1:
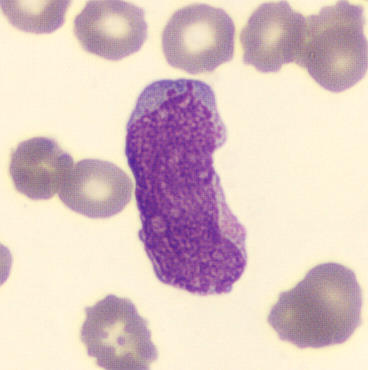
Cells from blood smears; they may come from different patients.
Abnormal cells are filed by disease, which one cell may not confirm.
Acute promyelocytic leukemia (AML-M3) cell.
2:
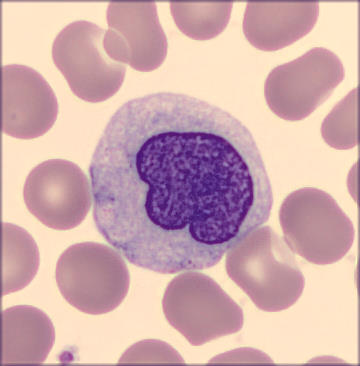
Monocyte.
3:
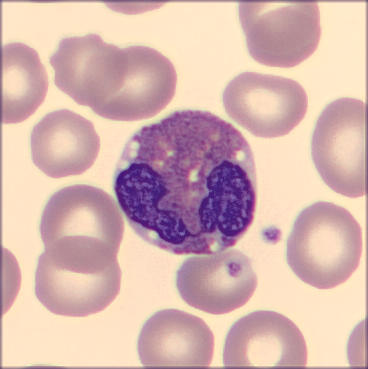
Eosinophil.
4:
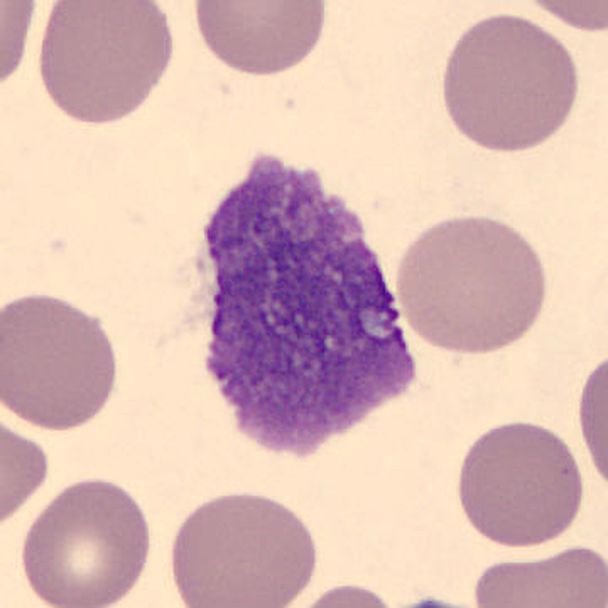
Lysed cell.